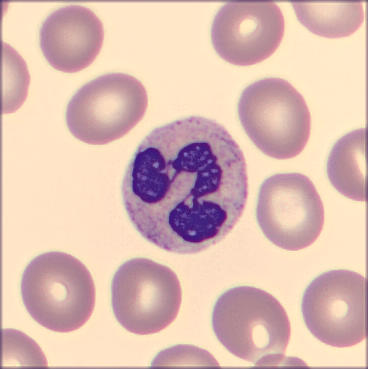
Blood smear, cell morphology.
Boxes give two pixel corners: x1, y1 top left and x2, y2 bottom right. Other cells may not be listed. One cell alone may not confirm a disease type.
x1=120 y1=116 x2=250 y2=256: neutrophil